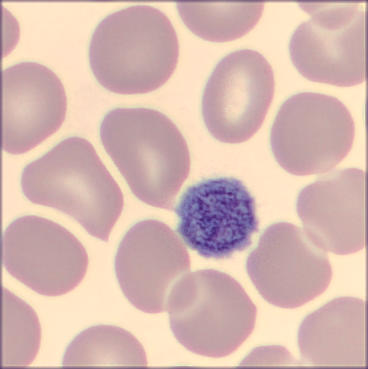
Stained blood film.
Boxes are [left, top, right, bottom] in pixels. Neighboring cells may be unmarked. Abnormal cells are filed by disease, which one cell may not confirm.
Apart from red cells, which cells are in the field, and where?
Giant platelet: [174, 176, 260, 258]